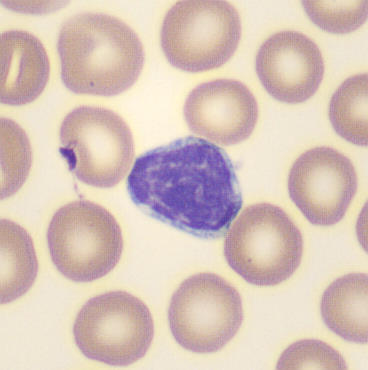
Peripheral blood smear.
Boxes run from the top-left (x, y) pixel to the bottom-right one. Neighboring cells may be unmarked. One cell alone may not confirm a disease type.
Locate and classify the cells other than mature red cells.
Chronic lymphocytic leukemia cell: (125, 132) to (246, 242)